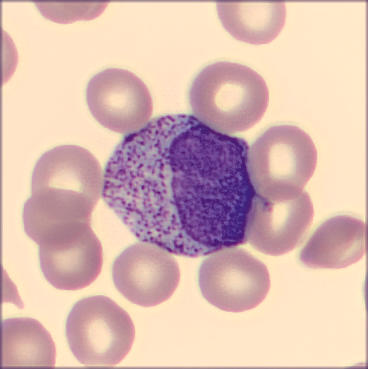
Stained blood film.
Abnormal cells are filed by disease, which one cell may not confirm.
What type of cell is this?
Promyelocyte.